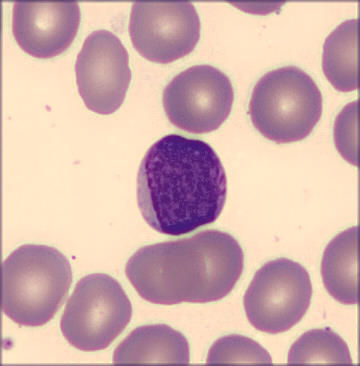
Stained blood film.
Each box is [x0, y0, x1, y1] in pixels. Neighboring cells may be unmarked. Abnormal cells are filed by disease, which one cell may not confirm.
Follicular lymphoma cell: [135, 133, 228, 237]